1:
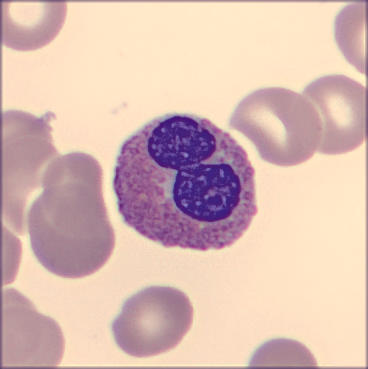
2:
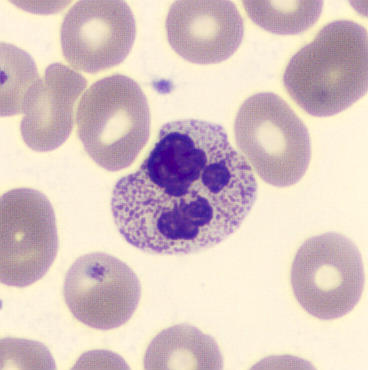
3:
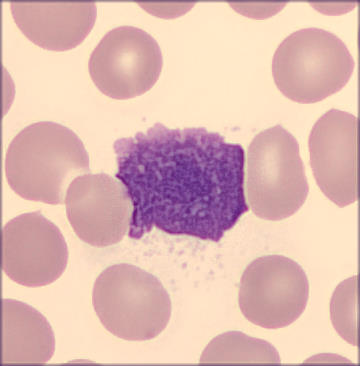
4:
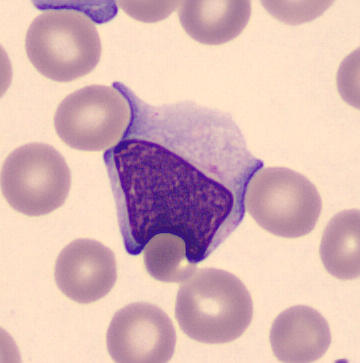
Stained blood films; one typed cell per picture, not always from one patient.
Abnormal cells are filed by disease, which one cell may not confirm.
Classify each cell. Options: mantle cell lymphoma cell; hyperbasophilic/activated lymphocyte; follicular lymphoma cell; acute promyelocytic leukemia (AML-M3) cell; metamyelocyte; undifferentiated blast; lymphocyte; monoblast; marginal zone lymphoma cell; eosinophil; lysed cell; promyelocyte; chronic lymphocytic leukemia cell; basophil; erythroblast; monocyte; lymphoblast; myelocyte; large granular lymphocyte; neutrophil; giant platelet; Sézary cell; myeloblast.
1: eosinophil
2: neutrophil
3: lysed cell
4: hyperbasophilic/activated lymphocyte